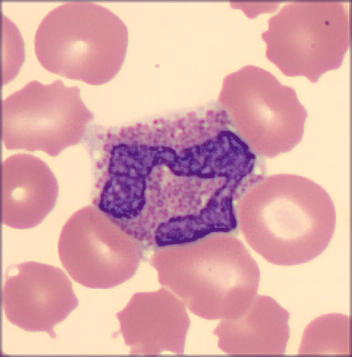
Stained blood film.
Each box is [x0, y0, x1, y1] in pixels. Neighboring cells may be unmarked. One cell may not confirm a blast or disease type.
Eosinophil: [90, 100, 258, 250]